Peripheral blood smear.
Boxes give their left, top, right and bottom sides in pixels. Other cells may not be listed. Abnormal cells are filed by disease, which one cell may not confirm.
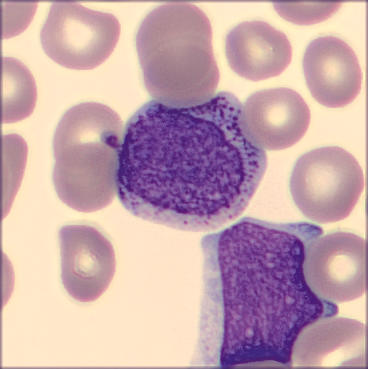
Myelocyte: left=115, top=87, right=266, bottom=232
Undifferentiated blast: left=190, top=215, right=333, bottom=366